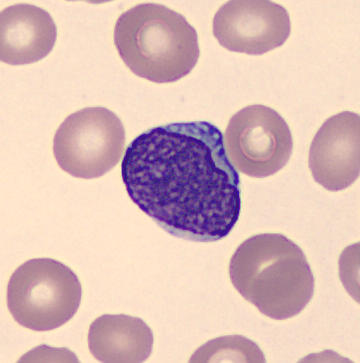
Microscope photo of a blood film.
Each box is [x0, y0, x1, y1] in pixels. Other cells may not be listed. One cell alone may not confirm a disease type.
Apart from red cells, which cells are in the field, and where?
Lymphoblast: [119, 118, 243, 244]